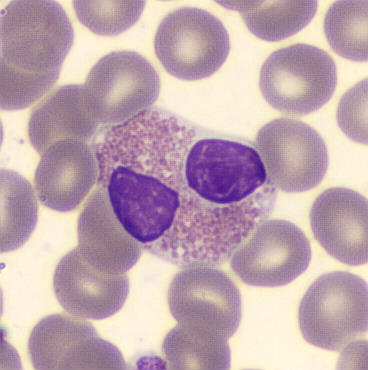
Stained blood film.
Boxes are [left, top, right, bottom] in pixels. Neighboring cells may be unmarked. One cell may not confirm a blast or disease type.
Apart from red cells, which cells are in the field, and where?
Eosinophil: [92, 105, 279, 271]